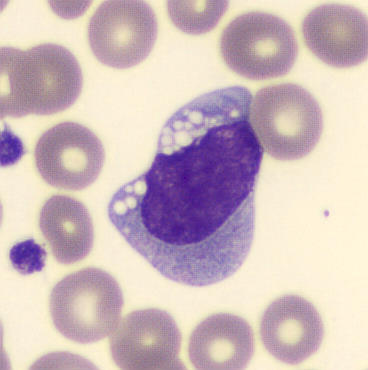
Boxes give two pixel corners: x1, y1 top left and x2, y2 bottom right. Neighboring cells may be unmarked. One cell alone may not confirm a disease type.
Stained blood film.
Monocyte: x1=108 y1=84 x2=265 y2=289